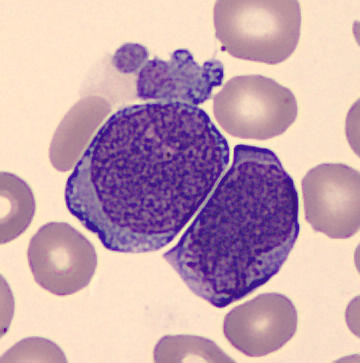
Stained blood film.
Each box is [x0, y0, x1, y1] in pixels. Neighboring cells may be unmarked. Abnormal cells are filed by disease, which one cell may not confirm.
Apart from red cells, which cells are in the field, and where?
Myeloblast: [66, 91, 233, 295]
Myeloblast: [163, 144, 303, 307]